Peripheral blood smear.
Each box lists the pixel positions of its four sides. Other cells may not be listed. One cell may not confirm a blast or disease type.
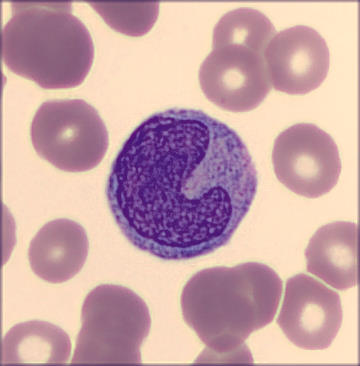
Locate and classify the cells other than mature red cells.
Monocyte: left=103, top=106, right=258, bottom=262